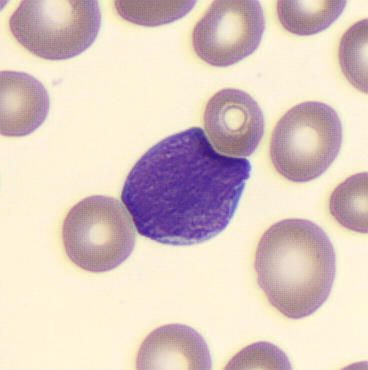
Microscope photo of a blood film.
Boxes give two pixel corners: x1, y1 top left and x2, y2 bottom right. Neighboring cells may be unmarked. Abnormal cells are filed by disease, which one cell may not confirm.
x1=119 y1=123 x2=255 y2=251: lymphoblast